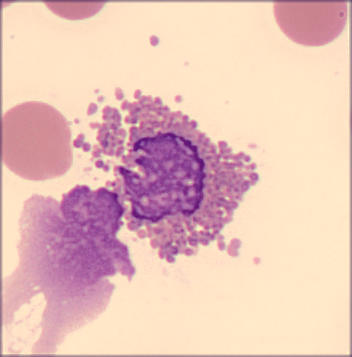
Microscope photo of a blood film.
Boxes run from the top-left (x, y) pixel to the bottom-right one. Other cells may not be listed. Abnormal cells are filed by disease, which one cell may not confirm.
(118, 98) to (257, 259): eosinophil